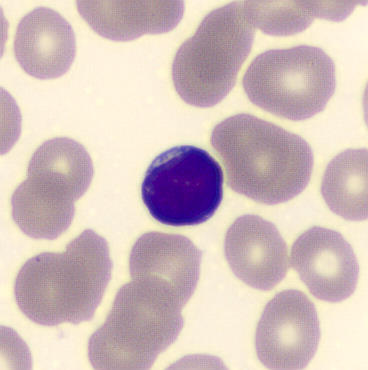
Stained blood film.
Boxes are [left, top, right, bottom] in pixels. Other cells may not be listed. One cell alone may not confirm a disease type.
Chronic lymphocytic leukemia cell: [137, 142, 225, 228]